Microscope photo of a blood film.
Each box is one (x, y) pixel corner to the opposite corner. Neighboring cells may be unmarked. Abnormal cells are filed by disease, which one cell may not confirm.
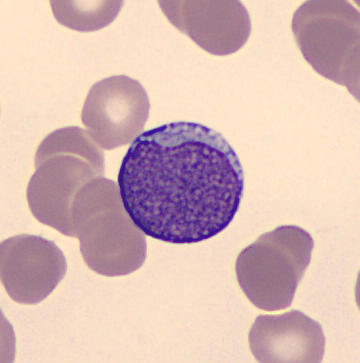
Myeloblast: (116, 118) to (247, 245)